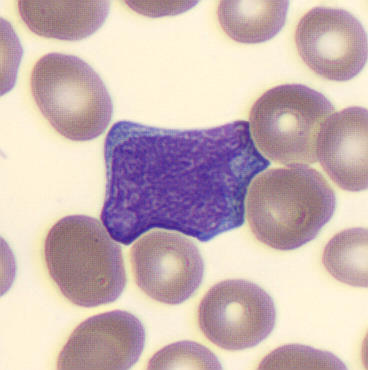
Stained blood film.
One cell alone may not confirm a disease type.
Myeloblast.